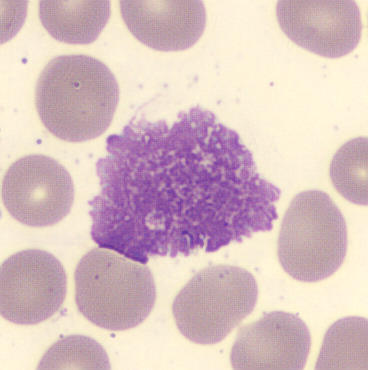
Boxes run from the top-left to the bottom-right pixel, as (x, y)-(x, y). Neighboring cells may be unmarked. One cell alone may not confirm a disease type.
Peripheral blood smear.
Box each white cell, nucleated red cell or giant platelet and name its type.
Lysed cell: (87, 103)-(277, 263)